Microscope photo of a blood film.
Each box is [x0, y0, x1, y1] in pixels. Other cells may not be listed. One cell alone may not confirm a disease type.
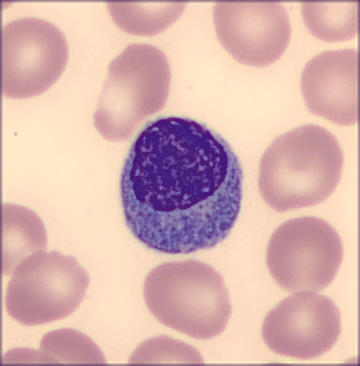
[116, 114, 246, 257]: hyperbasophilic/activated lymphocyte